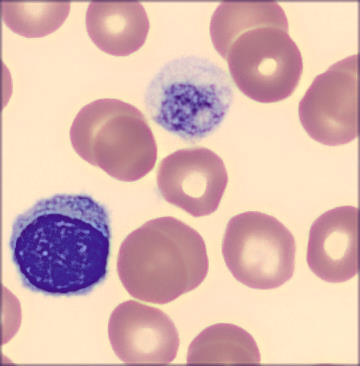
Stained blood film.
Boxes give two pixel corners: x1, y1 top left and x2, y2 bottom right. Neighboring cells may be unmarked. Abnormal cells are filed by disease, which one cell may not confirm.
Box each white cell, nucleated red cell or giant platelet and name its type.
Lymphocyte: x1=3 y1=180 x2=121 y2=296
Giant platelet: x1=143 y1=55 x2=232 y2=138